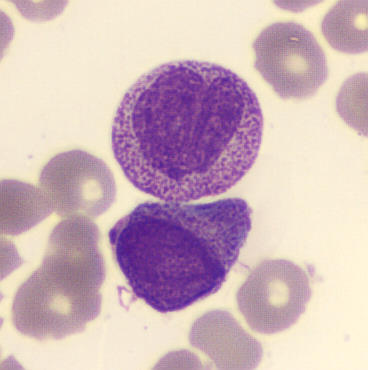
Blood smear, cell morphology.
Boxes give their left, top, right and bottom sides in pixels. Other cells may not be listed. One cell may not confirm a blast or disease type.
left=106, top=193, right=253, bottom=313: acute promyelocytic leukemia (AML-M3) cell